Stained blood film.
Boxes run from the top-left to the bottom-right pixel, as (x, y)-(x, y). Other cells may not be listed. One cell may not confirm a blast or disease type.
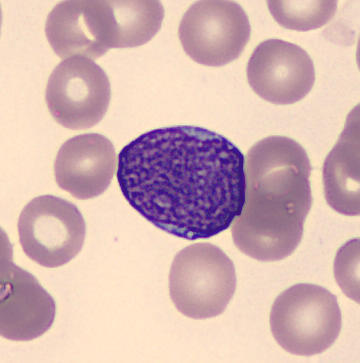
Lymphoblast: (115, 121)-(248, 241)